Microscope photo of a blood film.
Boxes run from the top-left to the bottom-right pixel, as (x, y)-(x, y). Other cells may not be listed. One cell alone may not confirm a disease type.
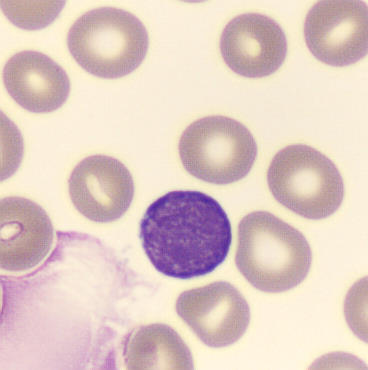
(137, 187)-(233, 279): follicular lymphoma cell